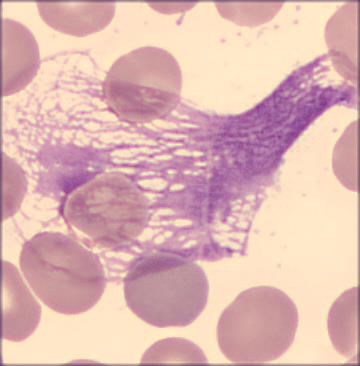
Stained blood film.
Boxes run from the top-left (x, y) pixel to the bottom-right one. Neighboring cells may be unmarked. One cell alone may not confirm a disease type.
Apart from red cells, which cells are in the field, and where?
Lysed cell: (9, 20) to (350, 266)